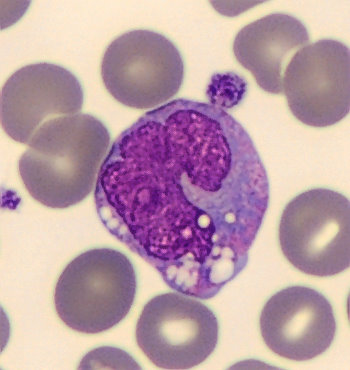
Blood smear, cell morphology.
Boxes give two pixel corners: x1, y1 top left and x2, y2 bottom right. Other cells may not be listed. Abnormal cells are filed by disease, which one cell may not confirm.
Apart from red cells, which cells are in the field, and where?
Monocyte: x1=94 y1=98 x2=270 y2=298